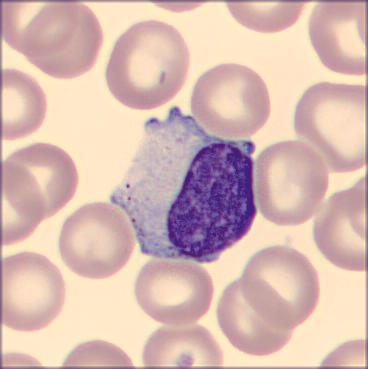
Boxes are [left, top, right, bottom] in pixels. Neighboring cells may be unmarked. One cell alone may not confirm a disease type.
Microscope photo of a blood film.
[109, 109, 260, 264]: large granular lymphocyte